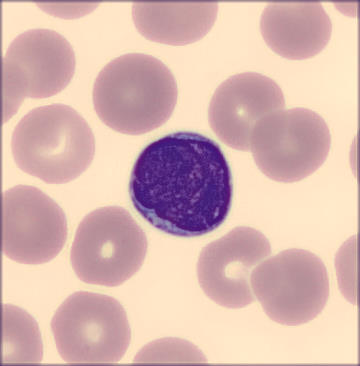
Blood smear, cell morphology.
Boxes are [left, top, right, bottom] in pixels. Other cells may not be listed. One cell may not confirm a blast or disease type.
Follicular lymphoma cell: [128, 129, 234, 238]